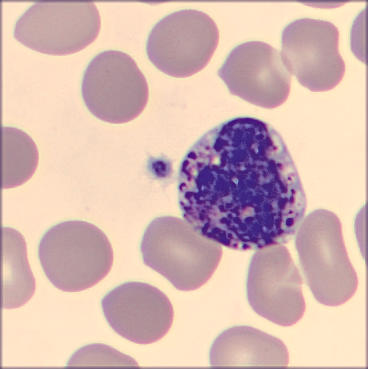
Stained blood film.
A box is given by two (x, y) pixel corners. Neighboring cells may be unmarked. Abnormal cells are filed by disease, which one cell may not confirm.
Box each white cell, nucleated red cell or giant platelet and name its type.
Basophil: (176, 114)-(307, 252)